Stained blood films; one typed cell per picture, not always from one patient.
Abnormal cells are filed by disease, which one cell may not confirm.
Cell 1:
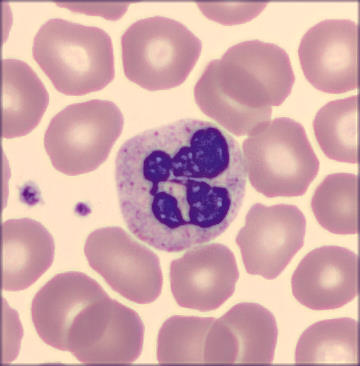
Neutrophil.
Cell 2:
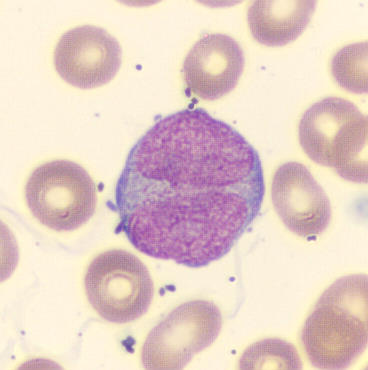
Acute promyelocytic leukemia (AML-M3) cell.
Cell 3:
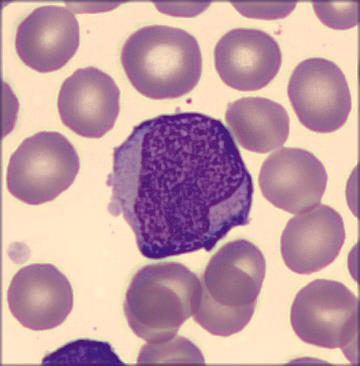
Acute promyelocytic leukemia (AML-M3) cell.